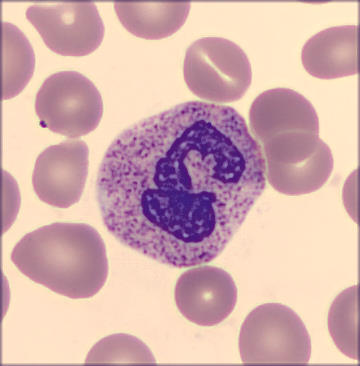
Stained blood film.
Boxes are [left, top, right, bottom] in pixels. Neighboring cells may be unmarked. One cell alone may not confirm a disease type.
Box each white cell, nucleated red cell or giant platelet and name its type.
Neutrophil: [92, 99, 267, 270]